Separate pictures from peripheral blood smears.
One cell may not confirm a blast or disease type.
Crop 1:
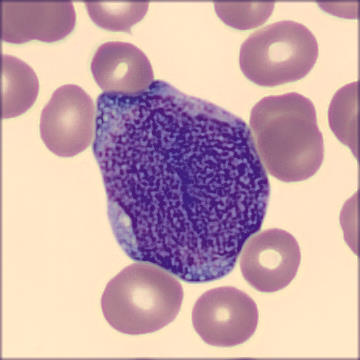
Acute promyelocytic leukemia (AML-M3) cell.
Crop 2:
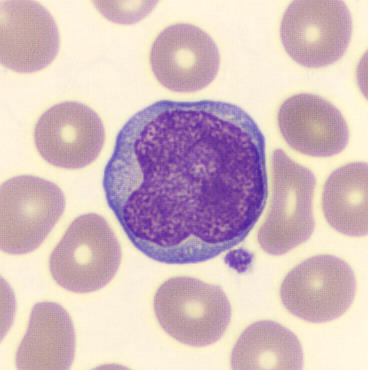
Hyperbasophilic/activated lymphocyte.
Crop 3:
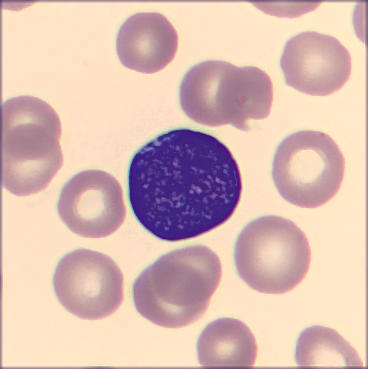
Lymphoblast.
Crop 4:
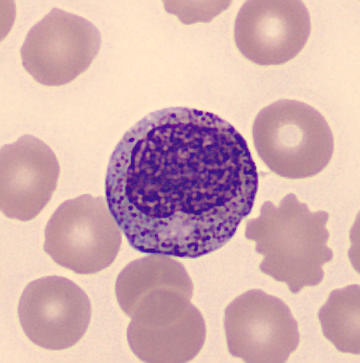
Myelocyte.